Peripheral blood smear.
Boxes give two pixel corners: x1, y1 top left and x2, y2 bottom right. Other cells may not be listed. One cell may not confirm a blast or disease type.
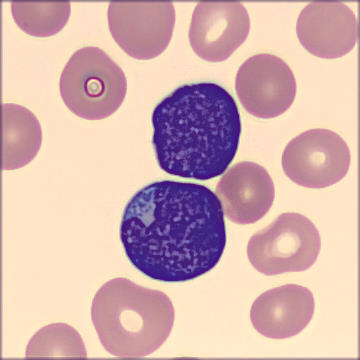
Lymphoblast: x1=118 y1=175 x2=229 y2=283
Lymphoblast: x1=148 y1=79 x2=242 y2=181